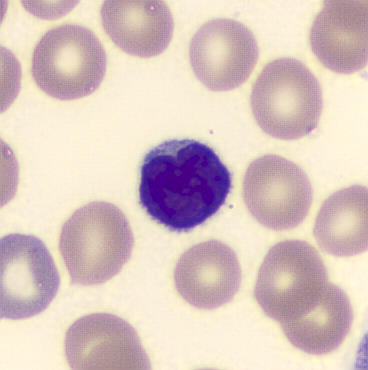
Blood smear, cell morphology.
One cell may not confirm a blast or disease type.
This is a lymphocyte.